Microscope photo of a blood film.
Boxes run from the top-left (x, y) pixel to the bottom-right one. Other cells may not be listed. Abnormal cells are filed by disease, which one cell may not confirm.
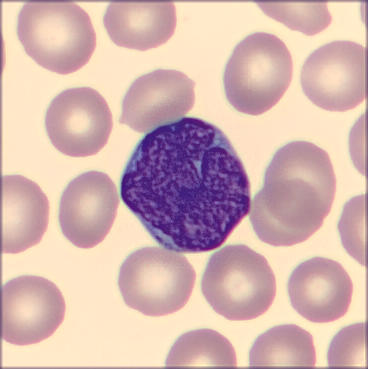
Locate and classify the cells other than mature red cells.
Lymphoblast: (117, 116) to (252, 254)